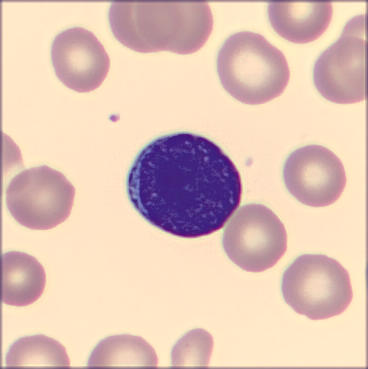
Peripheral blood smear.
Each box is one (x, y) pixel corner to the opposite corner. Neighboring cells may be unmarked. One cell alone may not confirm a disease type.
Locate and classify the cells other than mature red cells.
Lymphoblast: (126, 129) to (242, 240)